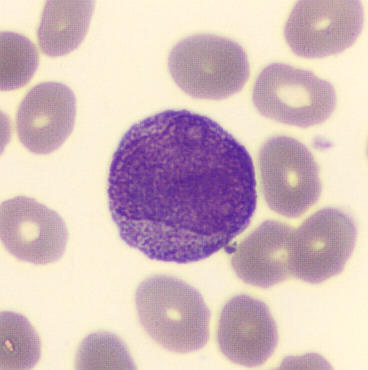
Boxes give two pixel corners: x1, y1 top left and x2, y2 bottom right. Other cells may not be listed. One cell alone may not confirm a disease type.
Peripheral blood smear.
Acute promyelocytic leukemia (AML-M3) cell: x1=103 y1=106 x2=258 y2=266